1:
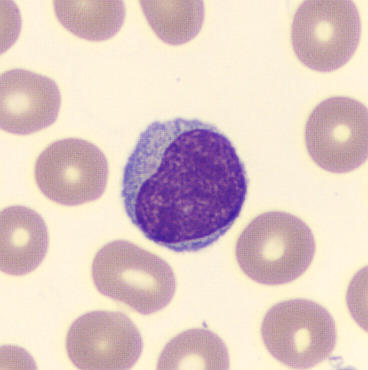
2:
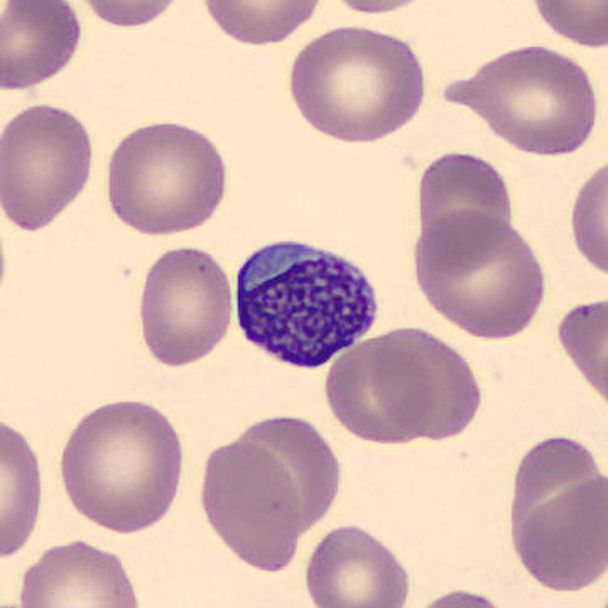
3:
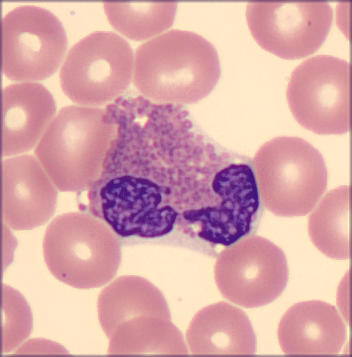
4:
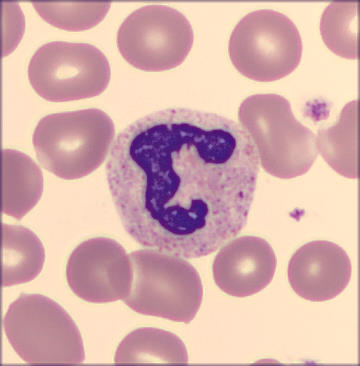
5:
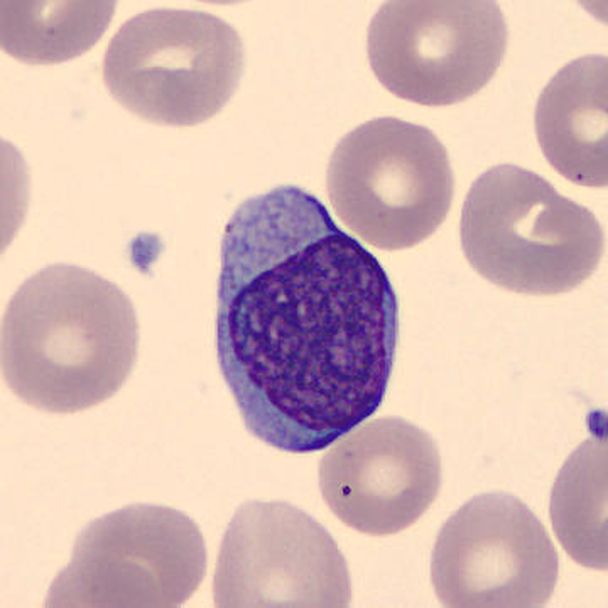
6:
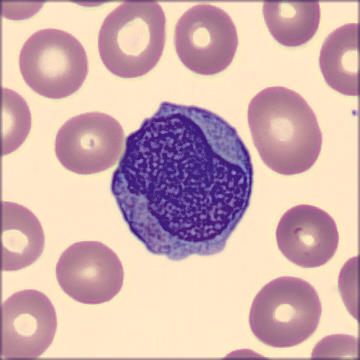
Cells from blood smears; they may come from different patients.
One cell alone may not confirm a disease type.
1: lymphocyte
2: giant platelet
3: eosinophil
4: neutrophil
5: marginal zone lymphoma cell
6: acute promyelocytic leukemia (AML-M3) cell